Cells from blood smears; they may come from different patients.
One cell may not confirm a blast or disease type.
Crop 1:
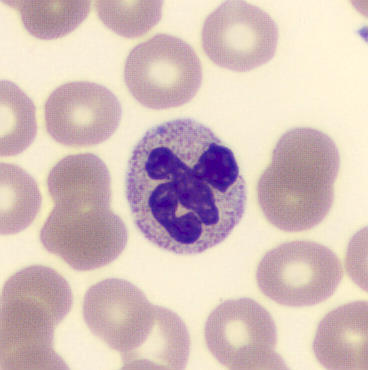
Neutrophil.
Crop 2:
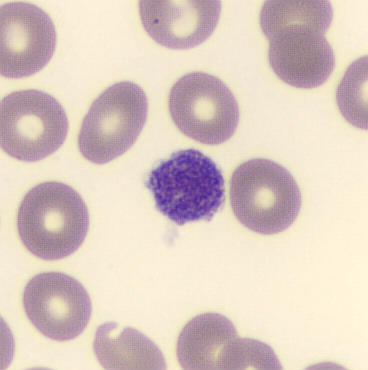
Giant platelet.